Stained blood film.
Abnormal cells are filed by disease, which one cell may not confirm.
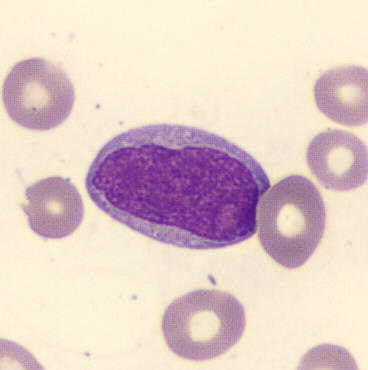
Myeloblast.